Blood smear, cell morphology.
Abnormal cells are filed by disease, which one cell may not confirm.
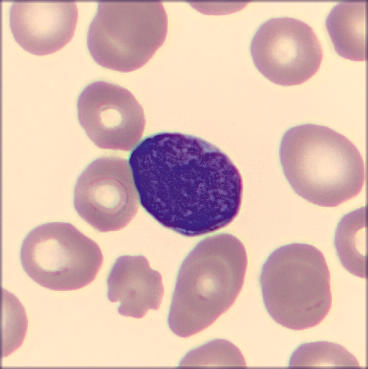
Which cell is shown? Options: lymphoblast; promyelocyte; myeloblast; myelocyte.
This is a lymphoblast.